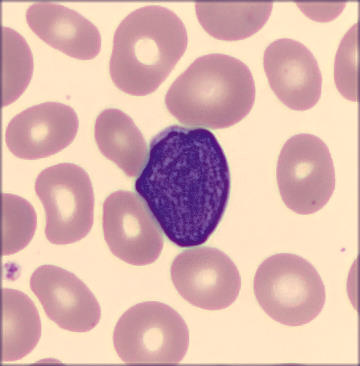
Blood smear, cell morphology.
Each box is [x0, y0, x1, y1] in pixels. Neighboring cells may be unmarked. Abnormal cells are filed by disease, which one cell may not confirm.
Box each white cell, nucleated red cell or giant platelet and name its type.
Lymphoblast: [135, 123, 232, 246]